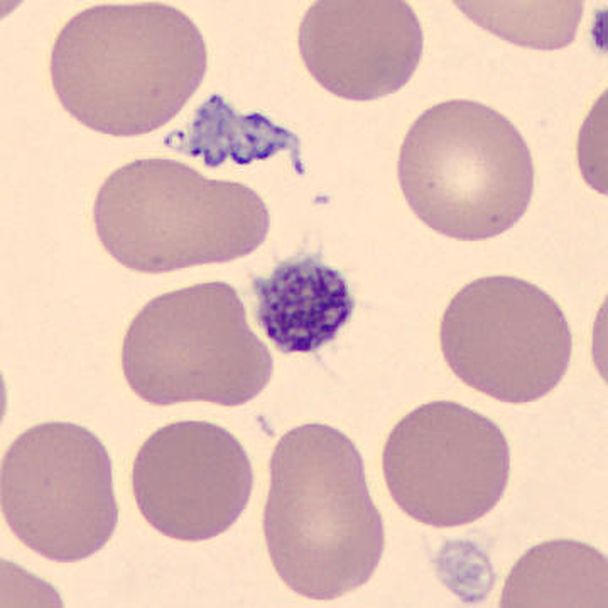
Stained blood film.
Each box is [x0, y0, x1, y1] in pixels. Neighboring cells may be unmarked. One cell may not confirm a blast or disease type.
Giant platelet: [251, 253, 356, 350]